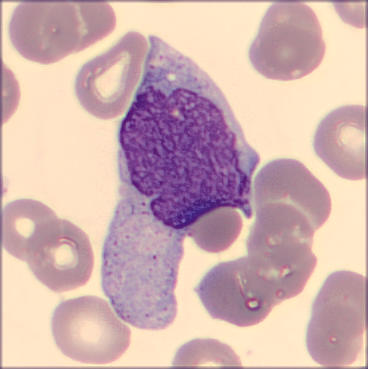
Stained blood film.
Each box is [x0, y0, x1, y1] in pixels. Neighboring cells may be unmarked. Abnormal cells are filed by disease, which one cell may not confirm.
Monocyte: [112, 33, 258, 251]